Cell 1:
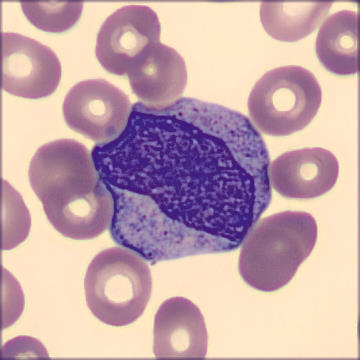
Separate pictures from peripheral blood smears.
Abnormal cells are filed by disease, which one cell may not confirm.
Acute promyelocytic leukemia (AML-M3) cell.
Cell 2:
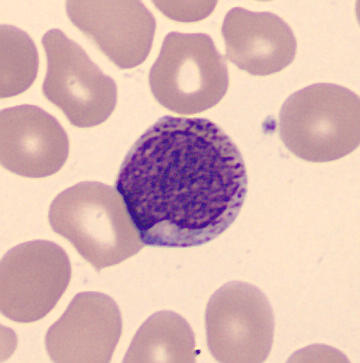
Myelocyte.